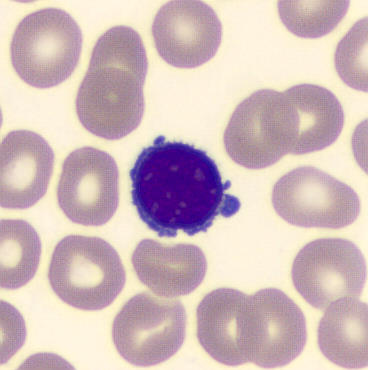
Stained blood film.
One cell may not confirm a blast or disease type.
Classified as a chronic lymphocytic leukemia cell.